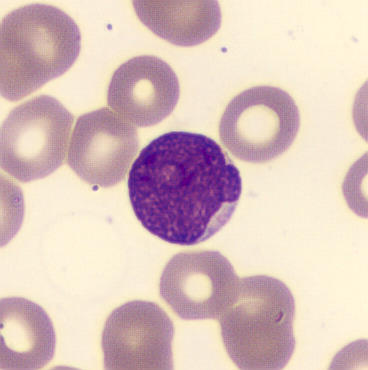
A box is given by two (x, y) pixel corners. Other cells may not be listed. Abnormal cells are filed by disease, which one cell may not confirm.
Blood smear, cell morphology.
Myeloblast: (126, 129)-(243, 247)